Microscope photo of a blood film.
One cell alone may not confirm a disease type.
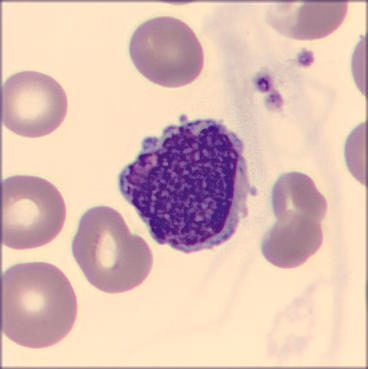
Classified as a lymphoblast.